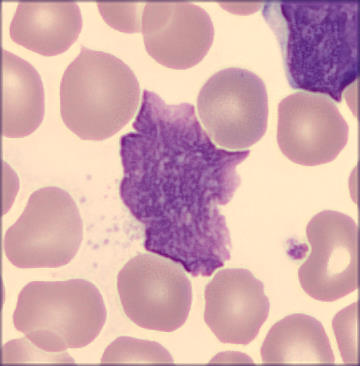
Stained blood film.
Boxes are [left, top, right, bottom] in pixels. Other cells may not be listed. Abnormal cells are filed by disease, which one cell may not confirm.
Lysed cell: [116, 94, 244, 278]